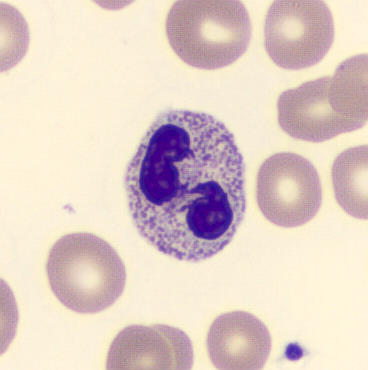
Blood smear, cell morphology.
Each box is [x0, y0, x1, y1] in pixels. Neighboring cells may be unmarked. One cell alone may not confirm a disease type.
[122, 105, 250, 263]: neutrophil